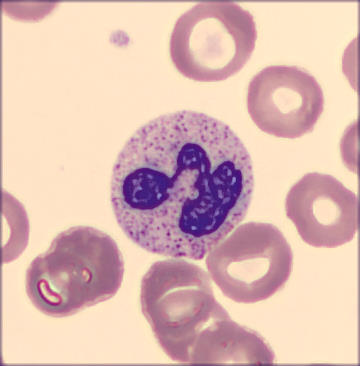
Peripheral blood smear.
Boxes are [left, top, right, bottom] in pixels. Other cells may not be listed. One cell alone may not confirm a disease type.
Neutrophil: [109, 108, 255, 260]